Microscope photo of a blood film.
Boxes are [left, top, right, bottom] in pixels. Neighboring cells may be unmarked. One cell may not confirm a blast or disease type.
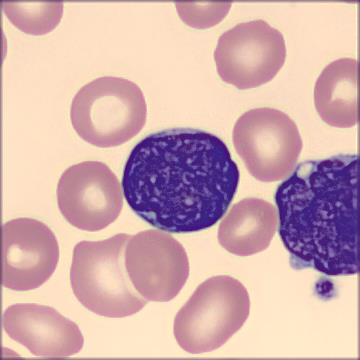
[122, 124, 240, 233]: undifferentiated blast
[264, 137, 360, 267]: undifferentiated blast